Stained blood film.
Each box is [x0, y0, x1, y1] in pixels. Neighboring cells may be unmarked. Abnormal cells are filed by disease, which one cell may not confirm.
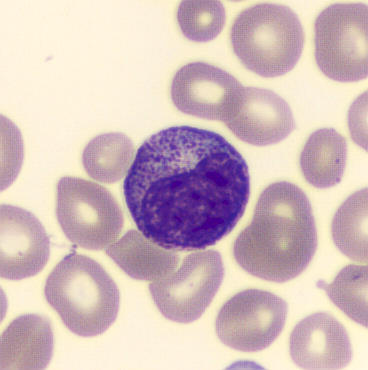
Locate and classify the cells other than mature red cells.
Promyelocyte: [122, 121, 254, 254]